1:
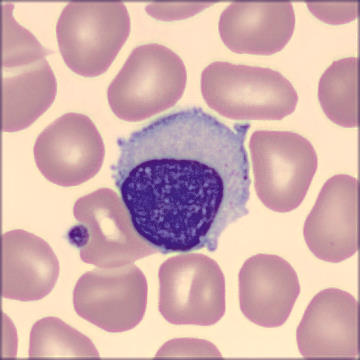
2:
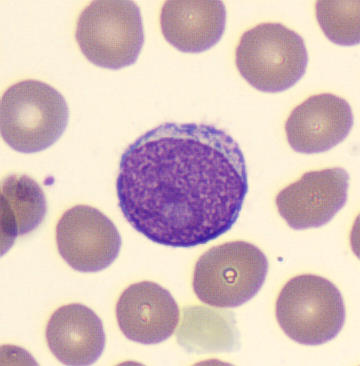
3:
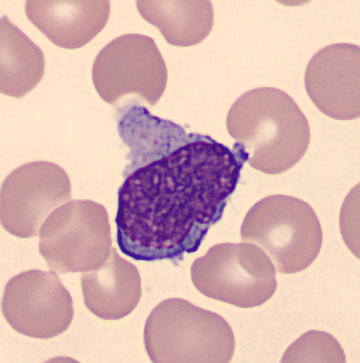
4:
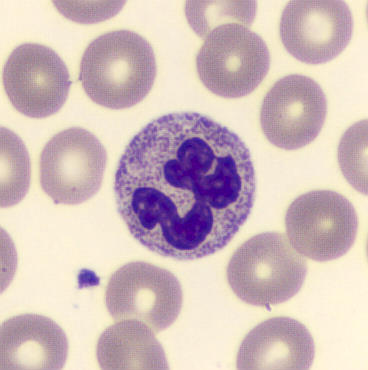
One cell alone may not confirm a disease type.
Stained blood films; one typed cell per picture, not always from one patient.
1: large granular lymphocyte
2: mantle cell lymphoma cell
3: large granular lymphocyte
4: neutrophil